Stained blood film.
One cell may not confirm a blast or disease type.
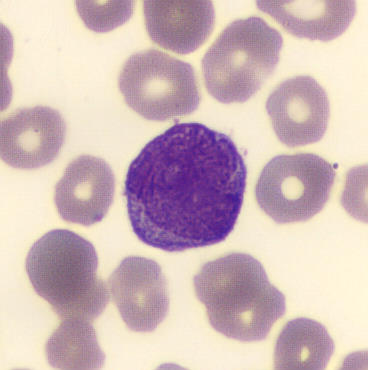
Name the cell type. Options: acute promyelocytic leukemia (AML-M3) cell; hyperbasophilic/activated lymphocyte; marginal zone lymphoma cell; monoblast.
The cell is an acute promyelocytic leukemia (AML-M3) cell.